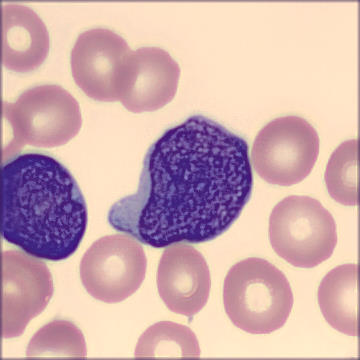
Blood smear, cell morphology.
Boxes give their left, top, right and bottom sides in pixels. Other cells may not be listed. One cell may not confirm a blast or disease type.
Undifferentiated blast: left=1, top=151, right=89, bottom=259
Undifferentiated blast: left=109, top=113, right=255, bottom=251